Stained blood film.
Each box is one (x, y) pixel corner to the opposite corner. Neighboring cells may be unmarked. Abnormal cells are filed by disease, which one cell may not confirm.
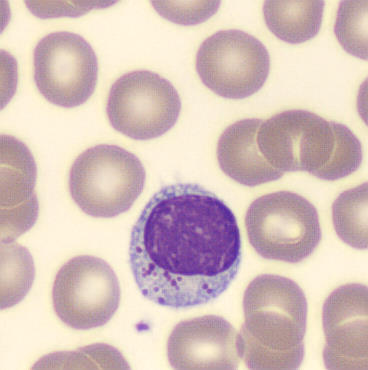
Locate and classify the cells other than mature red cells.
Large granular lymphocyte: (126, 179) to (244, 311)